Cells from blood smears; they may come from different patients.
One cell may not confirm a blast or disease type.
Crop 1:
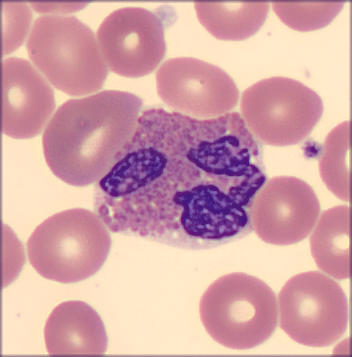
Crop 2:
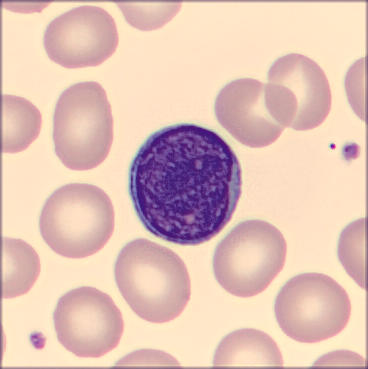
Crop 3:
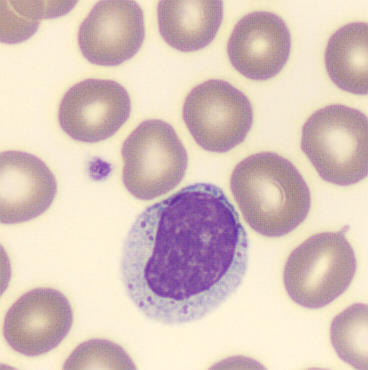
Crop 1: eosinophil
Crop 2: Sézary cell
Crop 3: large granular lymphocyte